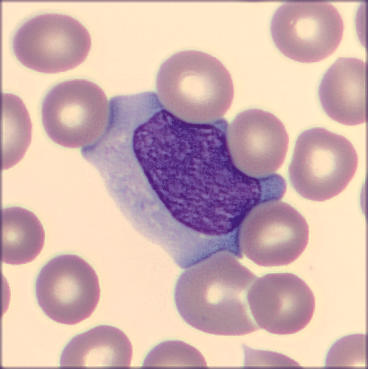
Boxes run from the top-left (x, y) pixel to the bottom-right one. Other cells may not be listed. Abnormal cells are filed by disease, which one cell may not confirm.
Peripheral blood smear.
Hyperbasophilic/activated lymphocyte: (82, 91) to (263, 269)